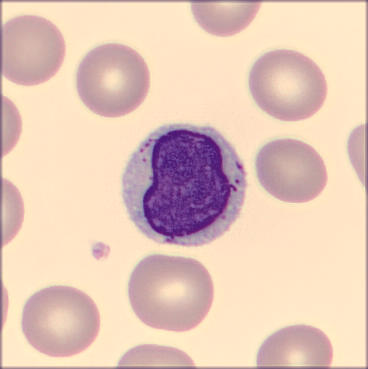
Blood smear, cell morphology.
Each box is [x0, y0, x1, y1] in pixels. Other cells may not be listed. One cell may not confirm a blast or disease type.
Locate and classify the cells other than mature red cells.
Large granular lymphocyte: [121, 122, 247, 248]